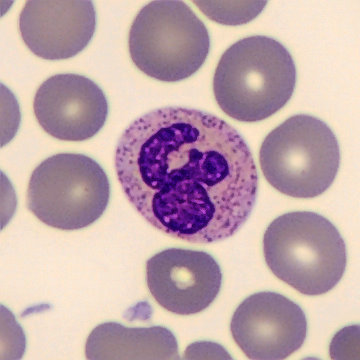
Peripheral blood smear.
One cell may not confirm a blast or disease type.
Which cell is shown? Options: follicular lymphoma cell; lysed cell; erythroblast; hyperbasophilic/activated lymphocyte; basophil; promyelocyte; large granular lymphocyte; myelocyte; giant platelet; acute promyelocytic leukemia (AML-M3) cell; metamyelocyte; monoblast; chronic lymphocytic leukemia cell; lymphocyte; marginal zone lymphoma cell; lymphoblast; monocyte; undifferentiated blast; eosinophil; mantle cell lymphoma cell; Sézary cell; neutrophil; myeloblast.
The cell is a neutrophil.